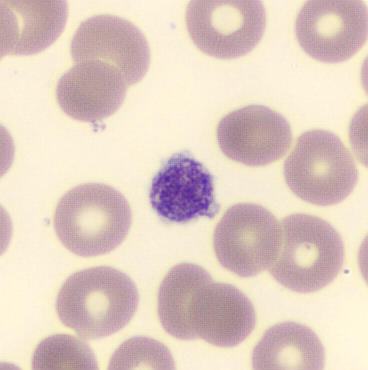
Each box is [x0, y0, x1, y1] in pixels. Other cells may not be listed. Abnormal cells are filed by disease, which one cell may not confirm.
Blood smear, cell morphology.
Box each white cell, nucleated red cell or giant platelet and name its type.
Giant platelet: [146, 152, 222, 224]